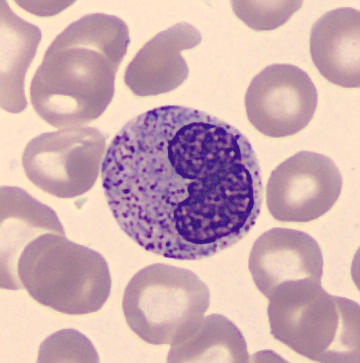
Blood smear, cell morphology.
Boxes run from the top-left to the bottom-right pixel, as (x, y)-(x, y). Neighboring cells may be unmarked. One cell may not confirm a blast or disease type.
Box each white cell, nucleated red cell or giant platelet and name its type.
Metamyelocyte: (99, 102)-(263, 262)